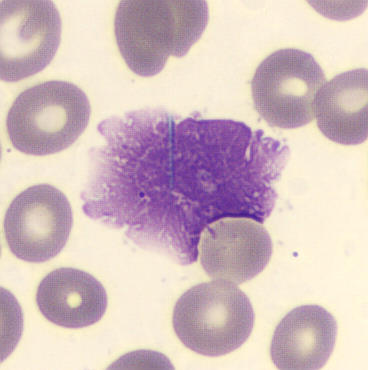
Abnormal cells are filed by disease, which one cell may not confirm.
Stained blood film.
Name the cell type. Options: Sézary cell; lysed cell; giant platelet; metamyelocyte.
Lysed cell.